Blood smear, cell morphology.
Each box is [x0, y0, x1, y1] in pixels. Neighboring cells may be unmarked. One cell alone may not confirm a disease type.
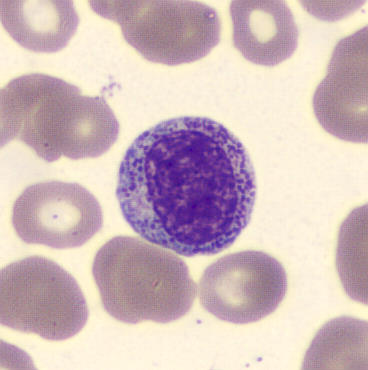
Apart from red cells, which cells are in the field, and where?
Myelocyte: [114, 112, 260, 259]